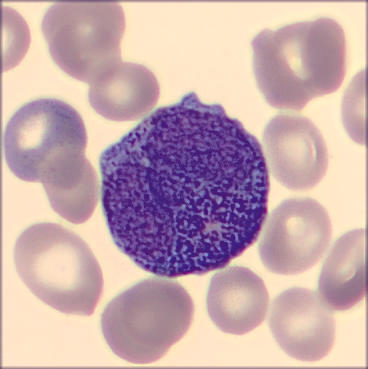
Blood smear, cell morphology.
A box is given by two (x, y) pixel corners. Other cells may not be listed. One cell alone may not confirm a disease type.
(95, 92)-(272, 279): acute promyelocytic leukemia (AML-M3) cell